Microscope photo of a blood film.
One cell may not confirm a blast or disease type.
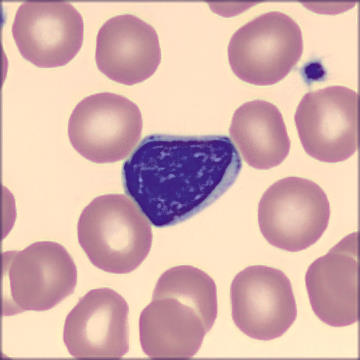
Cell type: chronic lymphocytic leukemia cell.